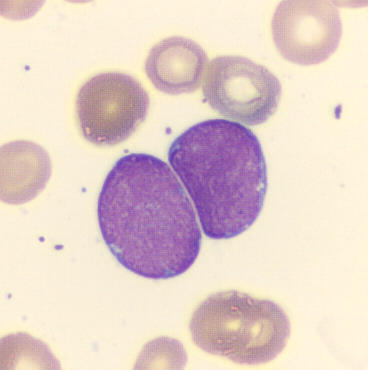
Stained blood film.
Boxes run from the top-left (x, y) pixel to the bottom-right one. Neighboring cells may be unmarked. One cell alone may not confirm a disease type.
Lymphoblast: (94, 150) to (202, 283)
Lymphoblast: (168, 117) to (271, 240)